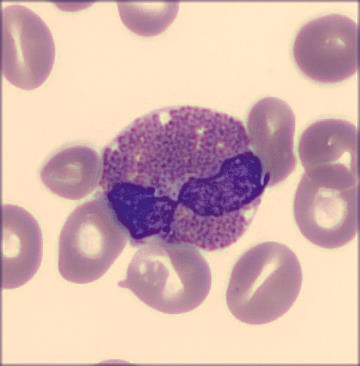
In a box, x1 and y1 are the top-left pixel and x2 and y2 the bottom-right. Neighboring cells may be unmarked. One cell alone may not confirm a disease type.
Peripheral blood smear.
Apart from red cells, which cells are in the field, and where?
Eosinophil: x1=97 y1=101 x2=268 y2=255